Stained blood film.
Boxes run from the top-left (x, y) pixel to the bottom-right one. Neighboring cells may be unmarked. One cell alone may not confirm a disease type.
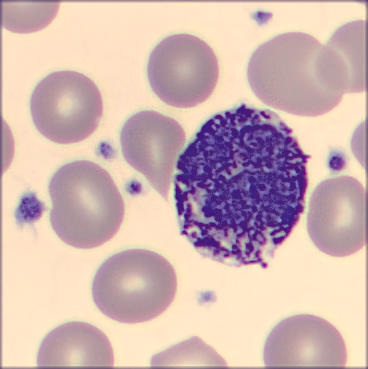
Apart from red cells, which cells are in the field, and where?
Basophil: (171, 104) to (311, 268)